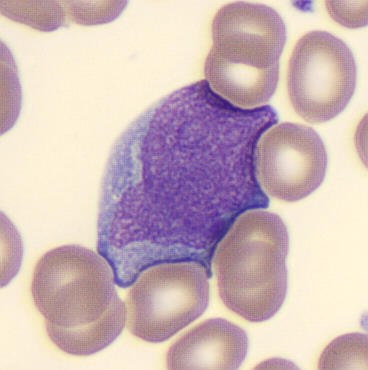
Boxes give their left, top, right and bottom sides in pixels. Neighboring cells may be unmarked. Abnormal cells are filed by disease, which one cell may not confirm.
Microscope photo of a blood film.
left=94, top=77, right=277, bottom=289: myeloblast